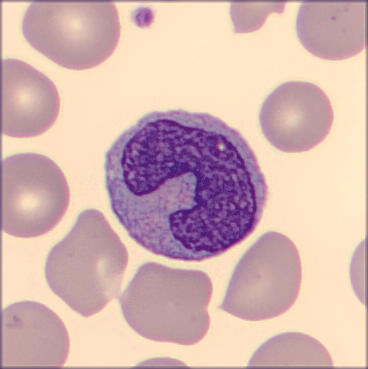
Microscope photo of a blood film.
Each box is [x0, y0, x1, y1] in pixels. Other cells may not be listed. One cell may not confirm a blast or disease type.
Monocyte: [102, 107, 269, 263]